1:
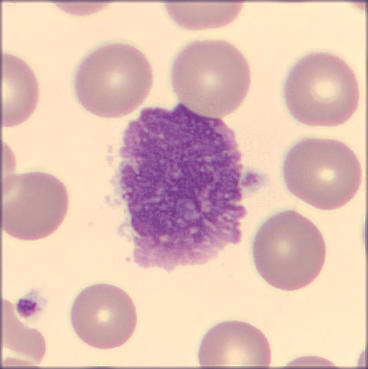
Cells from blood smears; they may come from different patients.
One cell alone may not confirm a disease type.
Lysed cell.
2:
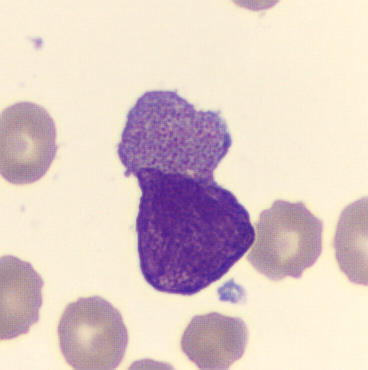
Lysed cell.
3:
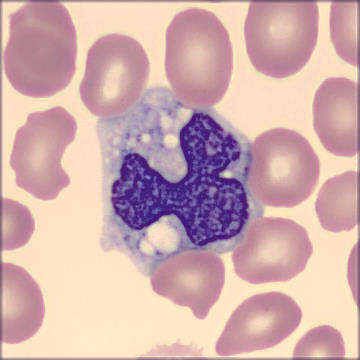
Monocyte.